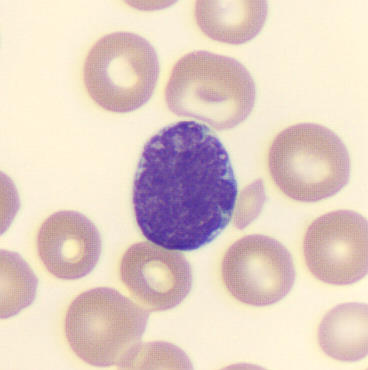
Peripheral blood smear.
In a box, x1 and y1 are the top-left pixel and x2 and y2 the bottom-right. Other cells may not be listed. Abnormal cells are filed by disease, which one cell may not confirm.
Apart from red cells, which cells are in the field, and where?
Lymphoblast: x1=128 y1=118 x2=242 y2=254